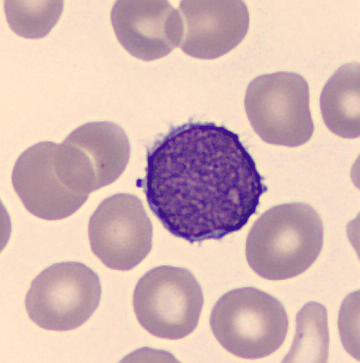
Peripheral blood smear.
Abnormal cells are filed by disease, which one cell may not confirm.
Mantle cell lymphoma cell.